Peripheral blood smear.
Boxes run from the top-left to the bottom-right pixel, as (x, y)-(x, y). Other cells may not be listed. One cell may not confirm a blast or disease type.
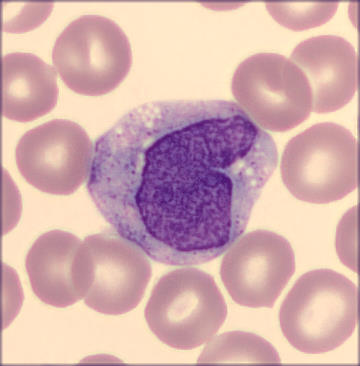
(84, 95)-(278, 268): monocyte